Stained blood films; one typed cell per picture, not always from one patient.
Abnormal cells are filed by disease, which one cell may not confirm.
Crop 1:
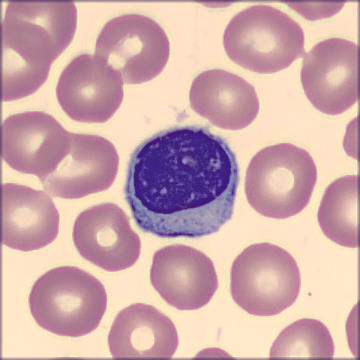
Large granular lymphocyte.
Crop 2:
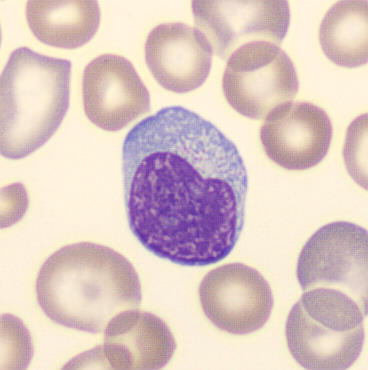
Hyperbasophilic/activated lymphocyte.
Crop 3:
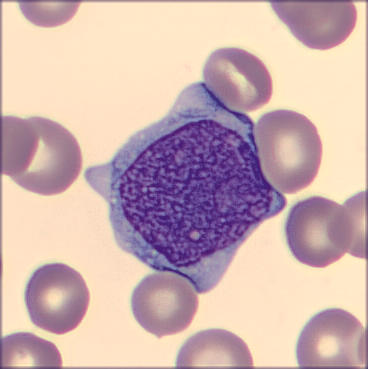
Lymphoblast.